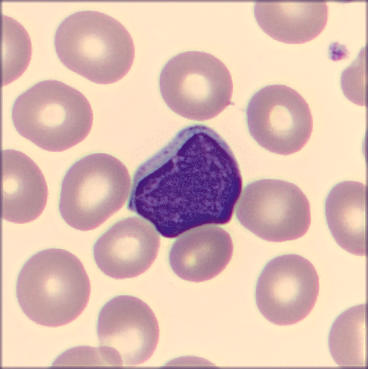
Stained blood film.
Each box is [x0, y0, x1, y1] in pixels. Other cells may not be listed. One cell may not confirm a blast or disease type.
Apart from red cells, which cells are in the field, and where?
Chronic lymphocytic leukemia cell: [128, 122, 242, 239]